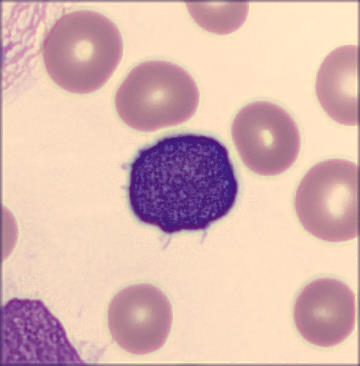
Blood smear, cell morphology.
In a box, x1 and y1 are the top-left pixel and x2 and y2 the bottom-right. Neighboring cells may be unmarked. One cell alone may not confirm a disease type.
x1=124 y1=131 x2=239 y2=235: lymphoblast